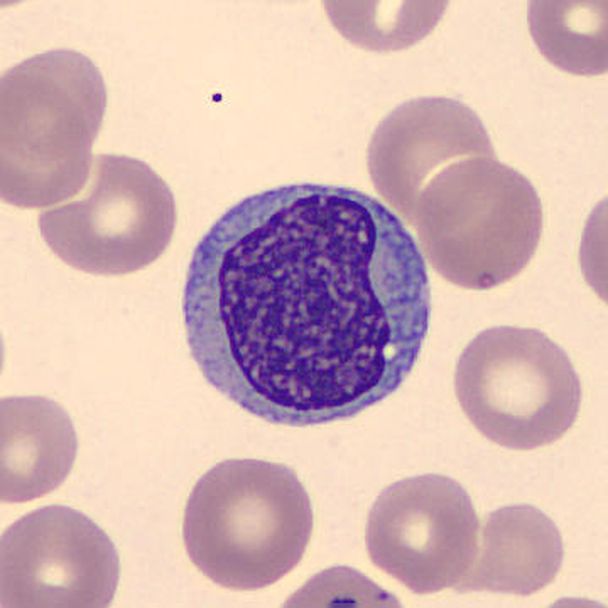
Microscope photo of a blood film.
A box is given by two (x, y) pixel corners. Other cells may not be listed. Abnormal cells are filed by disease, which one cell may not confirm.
Monoblast: (180, 176)-(434, 427)